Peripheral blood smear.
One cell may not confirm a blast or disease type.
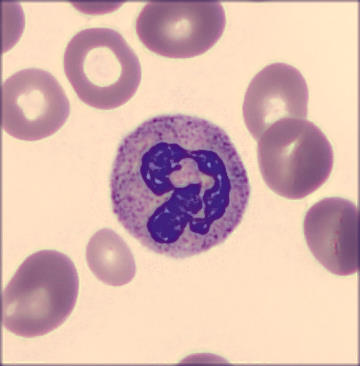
Neutrophil.